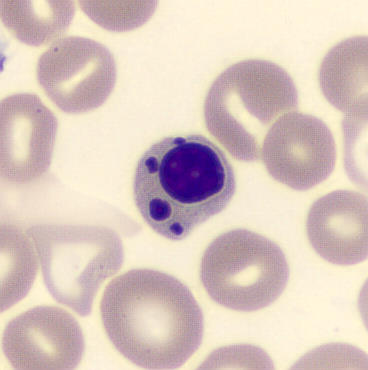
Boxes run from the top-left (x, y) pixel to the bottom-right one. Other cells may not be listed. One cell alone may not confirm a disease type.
Stained blood film.
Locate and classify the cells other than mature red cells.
Erythroblast: (132, 132) to (236, 240)